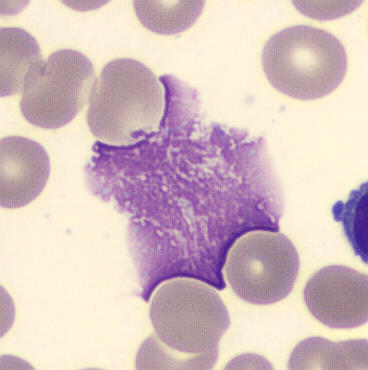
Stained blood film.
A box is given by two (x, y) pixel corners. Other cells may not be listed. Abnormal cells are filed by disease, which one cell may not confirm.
(83, 76)-(282, 303): lysed cell